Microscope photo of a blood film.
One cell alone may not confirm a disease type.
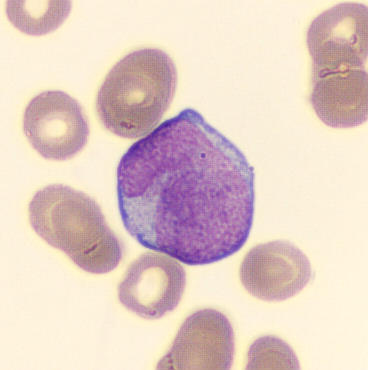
Acute promyelocytic leukemia (AML-M3) cell.